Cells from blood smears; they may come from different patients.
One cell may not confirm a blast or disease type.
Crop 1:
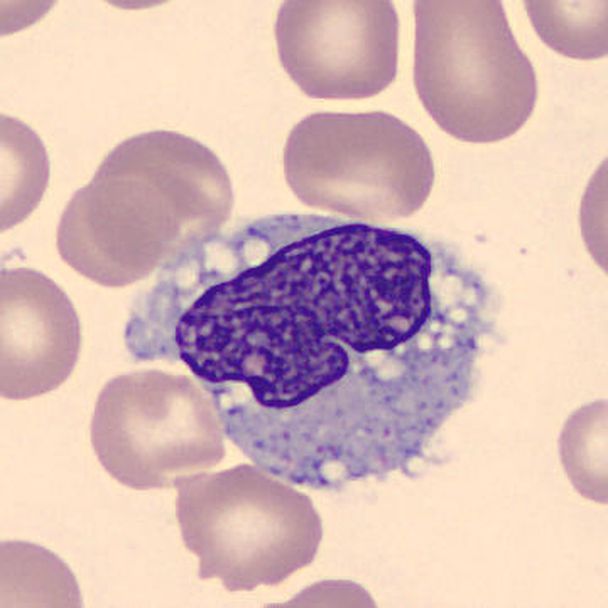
Monocyte.
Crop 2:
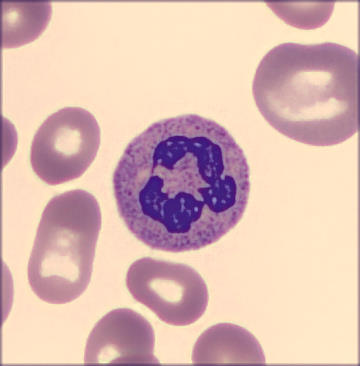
Neutrophil.
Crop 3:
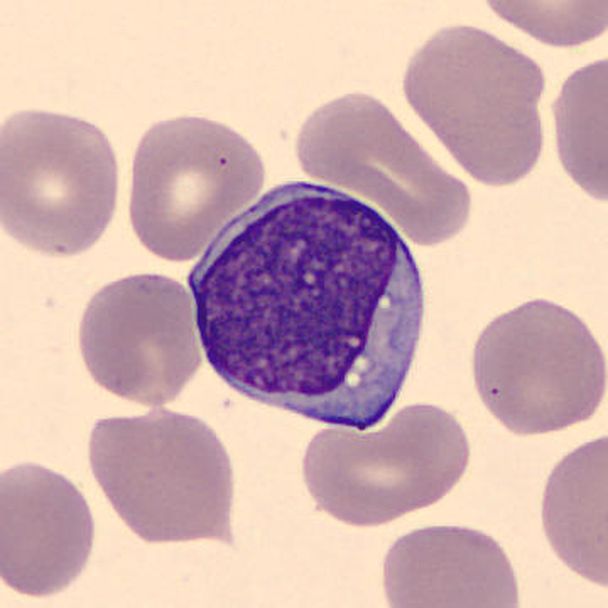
Marginal zone lymphoma cell.
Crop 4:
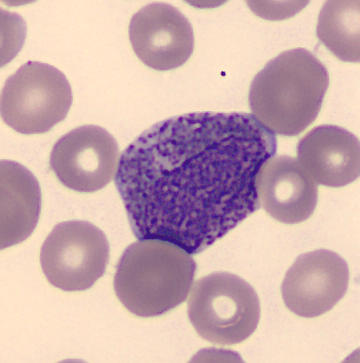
Promyelocyte.